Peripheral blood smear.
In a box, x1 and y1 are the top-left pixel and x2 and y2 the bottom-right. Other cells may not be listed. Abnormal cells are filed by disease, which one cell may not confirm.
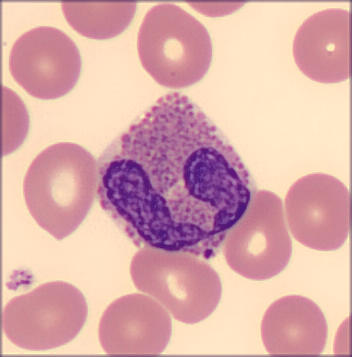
Eosinophil: x1=97 y1=91 x2=254 y2=259